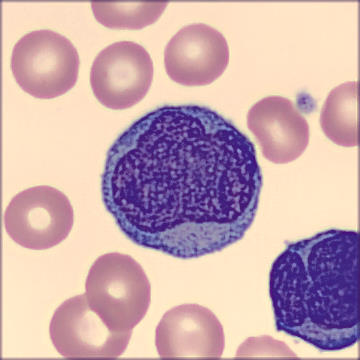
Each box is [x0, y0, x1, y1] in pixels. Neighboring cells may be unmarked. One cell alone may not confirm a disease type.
Stained blood film.
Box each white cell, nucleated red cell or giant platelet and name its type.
Acute promyelocytic leukemia (AML-M3) cell: [99, 102, 265, 260]
Acute promyelocytic leukemia (AML-M3) cell: [267, 225, 360, 355]